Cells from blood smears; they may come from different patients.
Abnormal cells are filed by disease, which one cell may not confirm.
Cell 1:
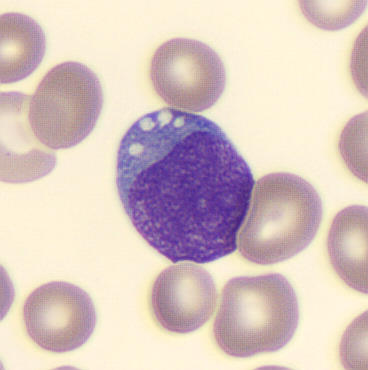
Myeloblast.
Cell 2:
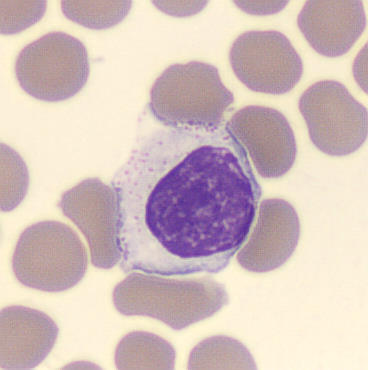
Large granular lymphocyte.
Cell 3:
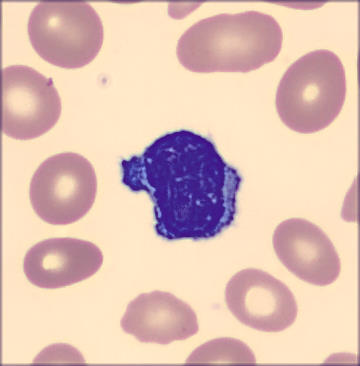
Lymphocyte.
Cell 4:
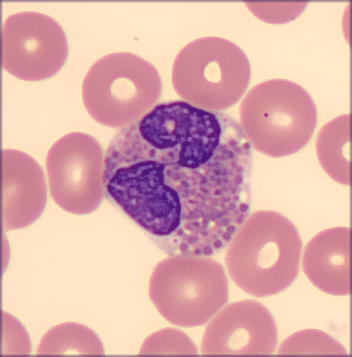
Eosinophil.
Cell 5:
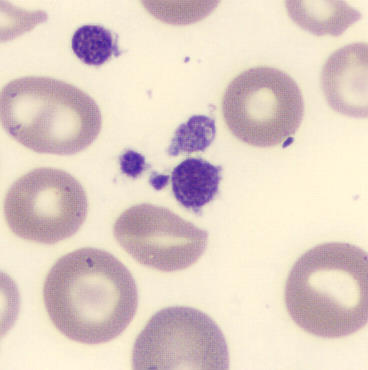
Giant platelet.
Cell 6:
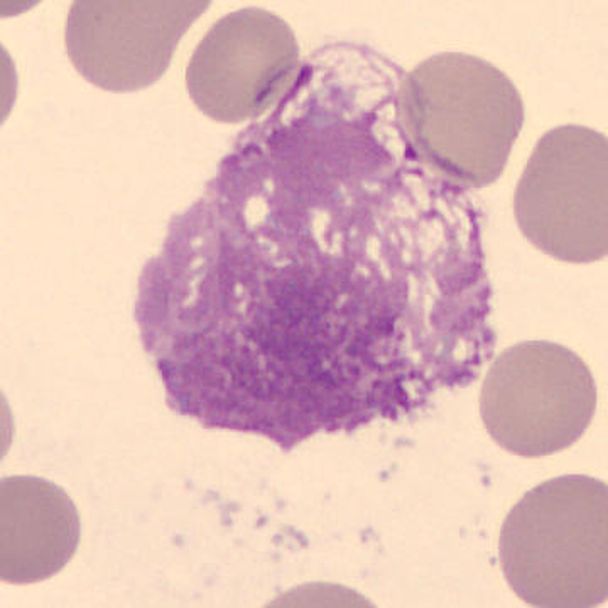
Lysed cell.